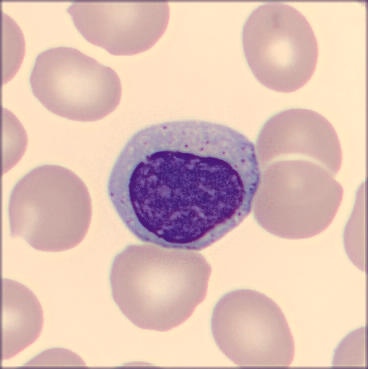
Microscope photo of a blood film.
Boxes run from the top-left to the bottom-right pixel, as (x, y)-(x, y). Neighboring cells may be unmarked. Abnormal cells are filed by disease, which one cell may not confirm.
(105, 117)-(259, 253): large granular lymphocyte